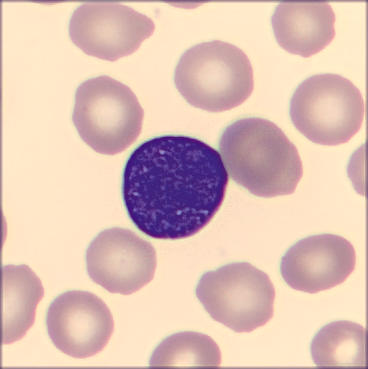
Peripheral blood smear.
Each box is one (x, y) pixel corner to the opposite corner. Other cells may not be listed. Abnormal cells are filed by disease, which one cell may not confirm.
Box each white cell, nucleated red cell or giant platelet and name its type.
Lymphoblast: (118, 132) to (228, 241)